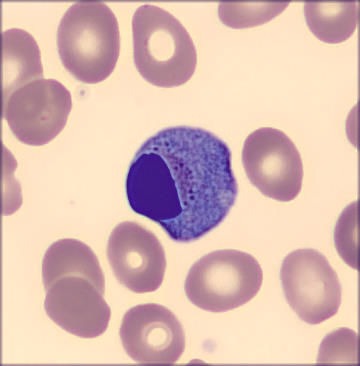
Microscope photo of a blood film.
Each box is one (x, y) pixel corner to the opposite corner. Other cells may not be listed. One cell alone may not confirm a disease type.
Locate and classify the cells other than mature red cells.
Erythroblast: (124, 122) to (238, 244)